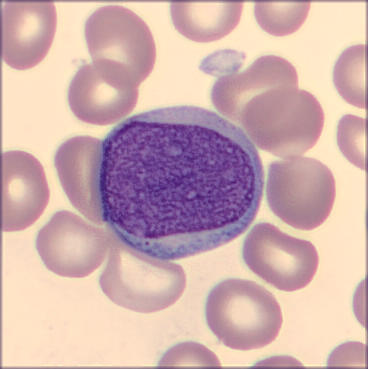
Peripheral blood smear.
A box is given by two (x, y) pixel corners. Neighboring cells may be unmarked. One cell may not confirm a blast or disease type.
(90, 104)-(264, 260): monoblast